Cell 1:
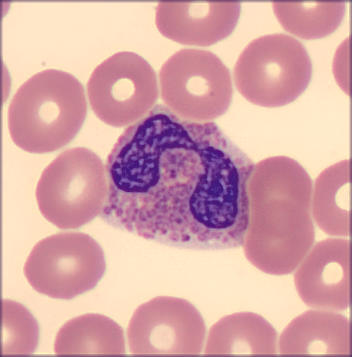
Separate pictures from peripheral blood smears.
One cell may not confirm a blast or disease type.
Eosinophil.
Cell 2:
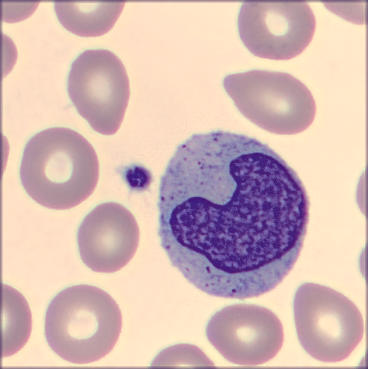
Monocyte.
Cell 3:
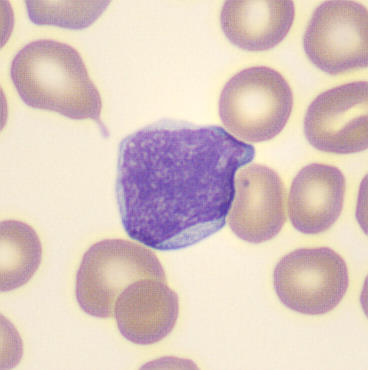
Undifferentiated blast.